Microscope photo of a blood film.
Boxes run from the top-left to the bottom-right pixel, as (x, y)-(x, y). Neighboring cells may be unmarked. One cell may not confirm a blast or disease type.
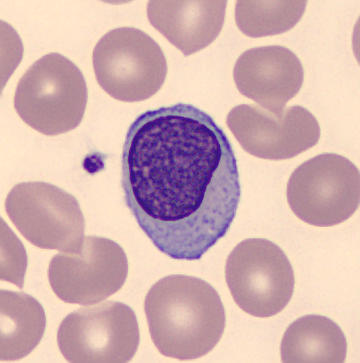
Large granular lymphocyte: (118, 100)-(242, 258)